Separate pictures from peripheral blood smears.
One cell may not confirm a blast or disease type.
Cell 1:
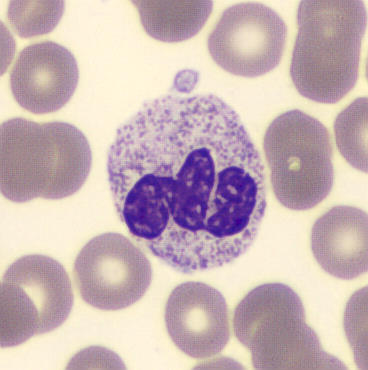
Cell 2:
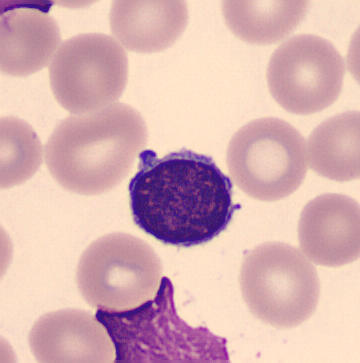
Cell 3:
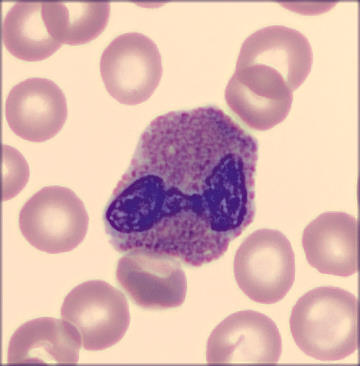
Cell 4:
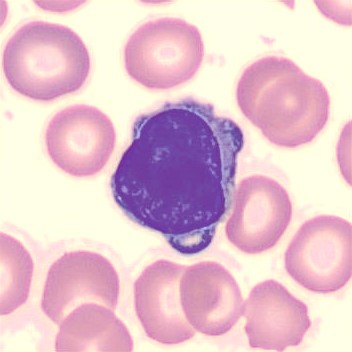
Cell 1: neutrophil
Cell 2: chronic lymphocytic leukemia cell
Cell 3: eosinophil
Cell 4: Sézary cell